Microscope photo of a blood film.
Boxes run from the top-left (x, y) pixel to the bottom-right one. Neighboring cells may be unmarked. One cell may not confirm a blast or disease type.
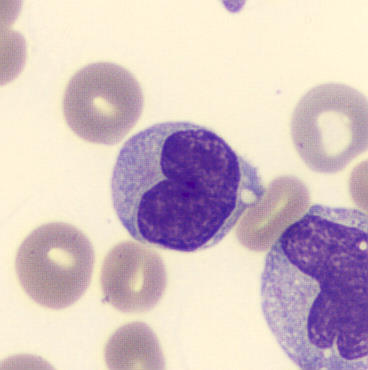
Lymphocyte: (107, 117) to (250, 255)
Monocyte: (268, 195) to (368, 364)